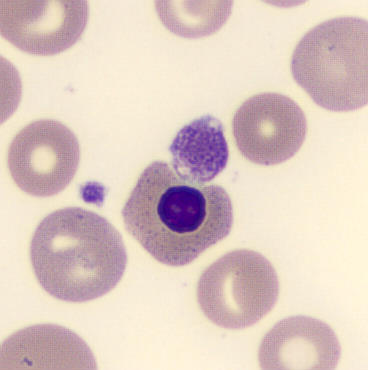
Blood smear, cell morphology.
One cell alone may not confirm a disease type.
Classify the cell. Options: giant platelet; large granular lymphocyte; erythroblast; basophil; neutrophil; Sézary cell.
Erythroblast.